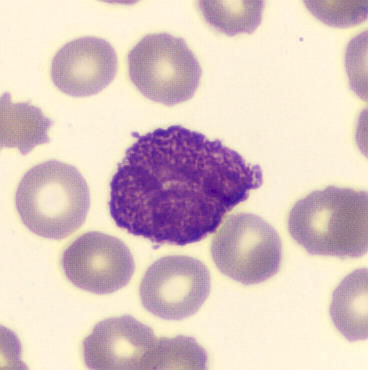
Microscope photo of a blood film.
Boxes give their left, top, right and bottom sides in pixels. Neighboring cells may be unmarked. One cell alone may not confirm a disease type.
left=104, top=121, right=260, bottom=249: acute promyelocytic leukemia (AML-M3) cell